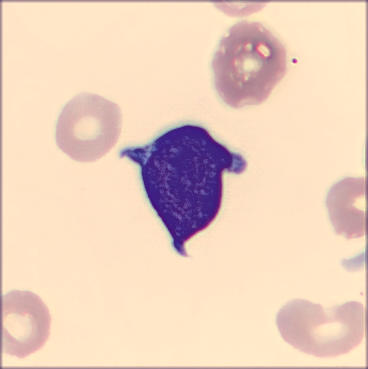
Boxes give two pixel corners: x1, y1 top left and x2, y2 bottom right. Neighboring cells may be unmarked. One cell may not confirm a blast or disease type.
Blood smear, cell morphology.
Lymphoblast: x1=135 y1=119 x2=237 y2=256